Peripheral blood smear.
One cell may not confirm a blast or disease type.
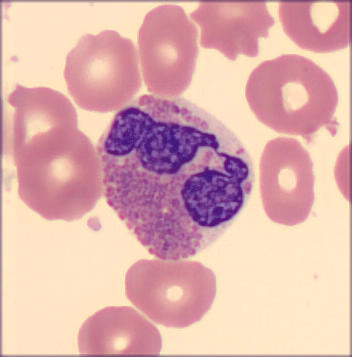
Classified as an eosinophil.